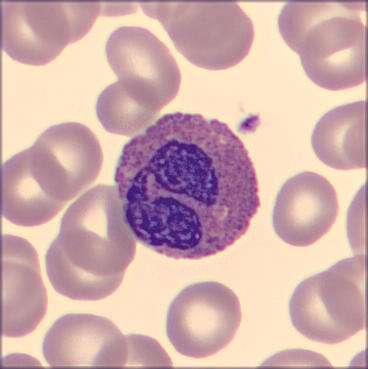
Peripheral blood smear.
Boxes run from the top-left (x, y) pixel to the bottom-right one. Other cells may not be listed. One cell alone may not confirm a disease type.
Eosinophil: (112, 110) to (261, 262)